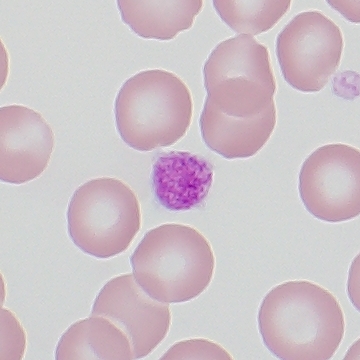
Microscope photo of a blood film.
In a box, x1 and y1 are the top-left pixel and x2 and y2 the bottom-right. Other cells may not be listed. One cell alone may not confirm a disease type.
x1=149 y1=149 x2=215 y2=212: giant platelet